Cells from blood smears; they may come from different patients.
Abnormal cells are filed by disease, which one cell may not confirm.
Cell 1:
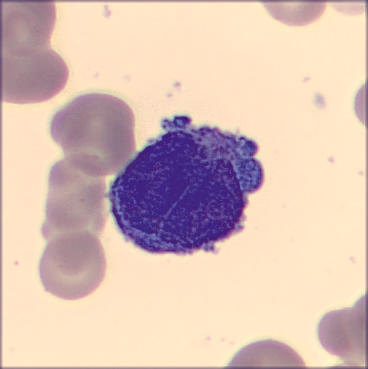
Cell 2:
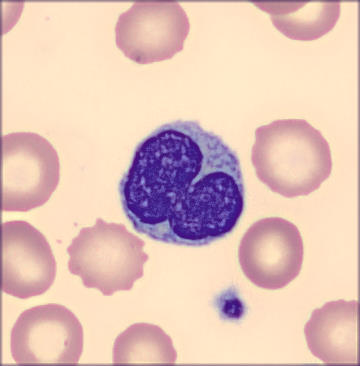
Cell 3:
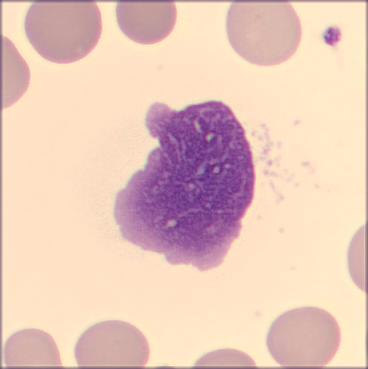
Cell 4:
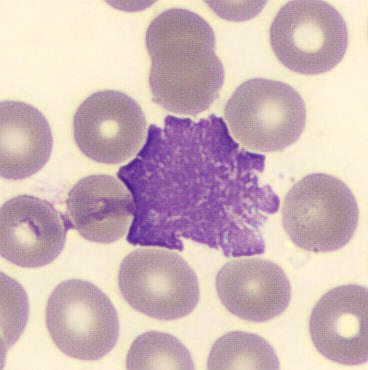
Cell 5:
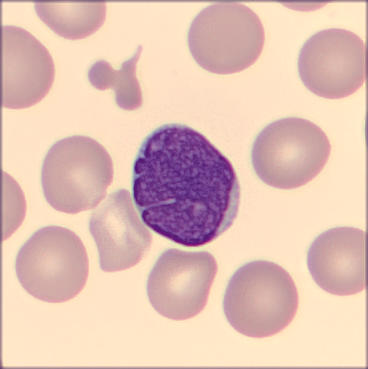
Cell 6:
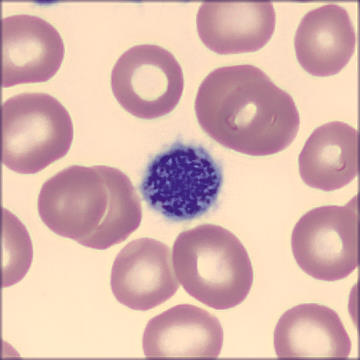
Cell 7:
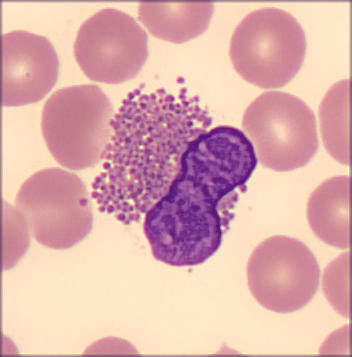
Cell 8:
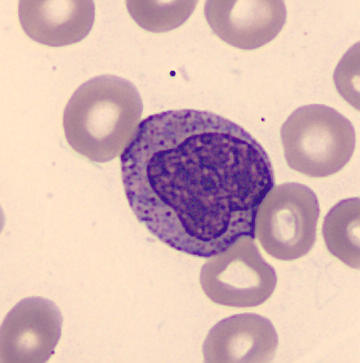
Cell 1: acute promyelocytic leukemia (AML-M3) cell
Cell 2: follicular lymphoma cell
Cell 3: lysed cell
Cell 4: lysed cell
Cell 5: follicular lymphoma cell
Cell 6: giant platelet
Cell 7: eosinophil
Cell 8: myelocyte